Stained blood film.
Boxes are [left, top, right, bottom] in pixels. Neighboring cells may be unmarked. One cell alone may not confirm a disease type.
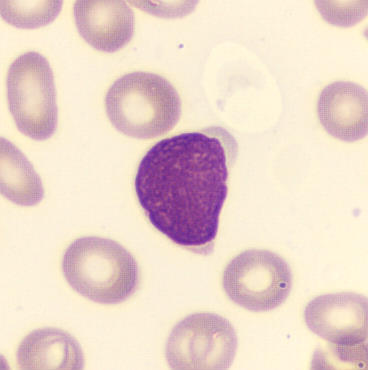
Lymphoblast: [133, 125, 236, 256]